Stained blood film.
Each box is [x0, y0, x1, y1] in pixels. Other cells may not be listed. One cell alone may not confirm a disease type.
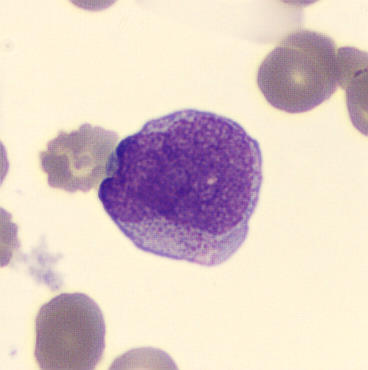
Acute promyelocytic leukemia (AML-M3) cell: [97, 105, 266, 270]